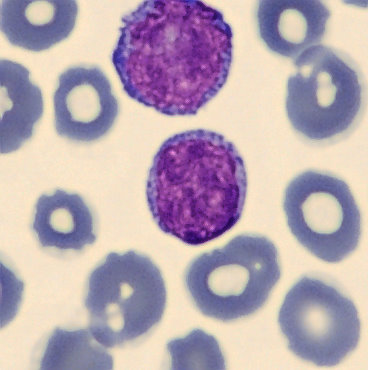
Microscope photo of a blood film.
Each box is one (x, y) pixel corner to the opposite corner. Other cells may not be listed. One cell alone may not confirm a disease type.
Chronic lymphocytic leukemia cell: (143, 126) to (248, 248)